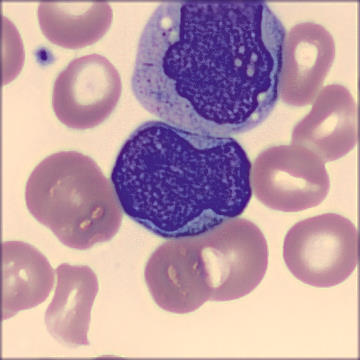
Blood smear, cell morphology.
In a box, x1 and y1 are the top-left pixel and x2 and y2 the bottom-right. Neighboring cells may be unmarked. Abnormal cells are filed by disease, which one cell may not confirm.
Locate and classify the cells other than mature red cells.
Myeloblast: x1=108 y1=114 x2=254 y2=239
Monocyte: x1=132 y1=0 x2=265 y2=126